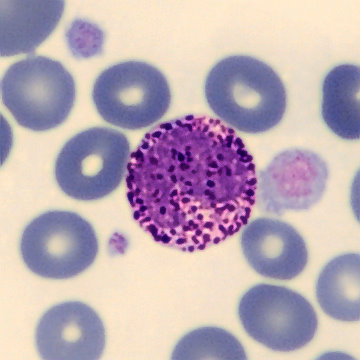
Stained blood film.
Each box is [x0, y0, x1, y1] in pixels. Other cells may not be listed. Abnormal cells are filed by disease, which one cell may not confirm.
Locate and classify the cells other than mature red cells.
Basophil: [124, 113, 259, 254]
Basophil: [347, 150, 359, 245]